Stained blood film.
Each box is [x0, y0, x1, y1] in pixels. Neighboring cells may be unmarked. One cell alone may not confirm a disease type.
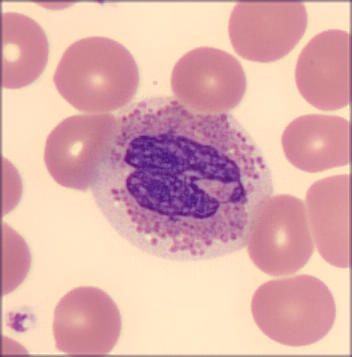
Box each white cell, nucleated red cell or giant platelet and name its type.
Eosinophil: [89, 95, 273, 264]